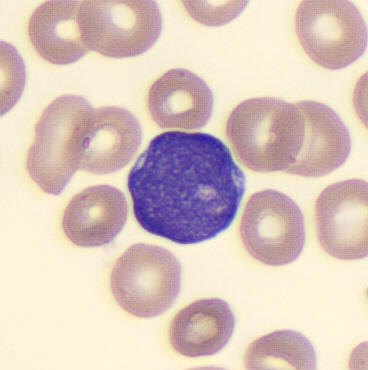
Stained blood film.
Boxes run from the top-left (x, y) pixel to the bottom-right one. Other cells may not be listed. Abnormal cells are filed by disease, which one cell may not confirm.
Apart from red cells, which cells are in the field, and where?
Undifferentiated blast: (126, 127) to (247, 248)